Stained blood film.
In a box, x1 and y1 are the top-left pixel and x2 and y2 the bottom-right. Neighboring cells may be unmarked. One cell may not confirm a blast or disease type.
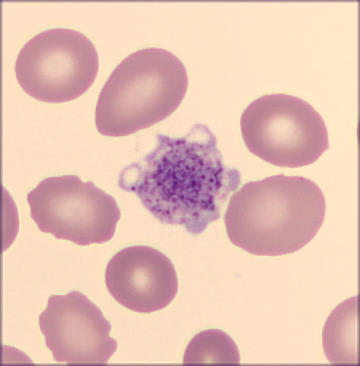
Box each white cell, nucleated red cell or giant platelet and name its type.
Giant platelet: x1=134 y1=124 x2=225 y2=235